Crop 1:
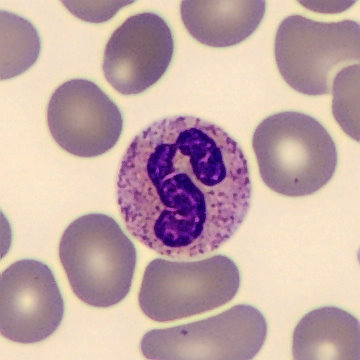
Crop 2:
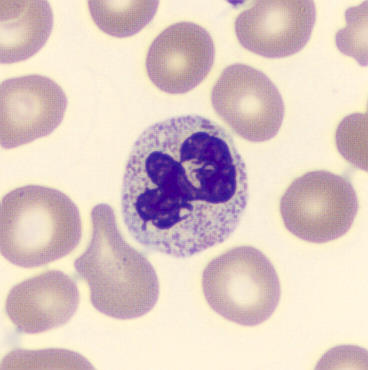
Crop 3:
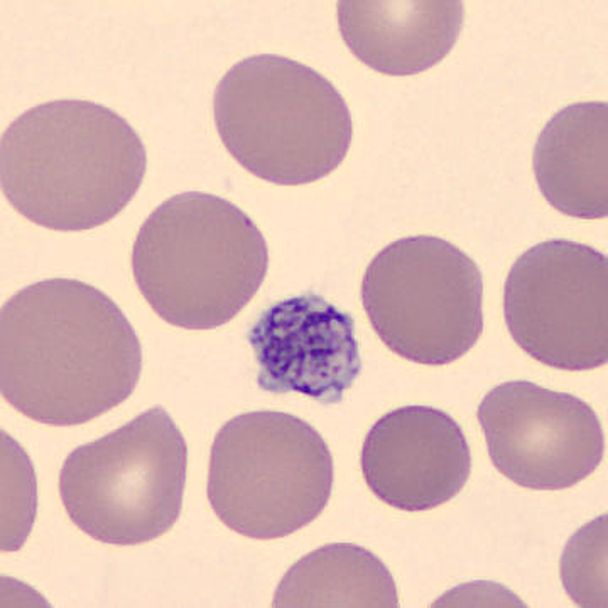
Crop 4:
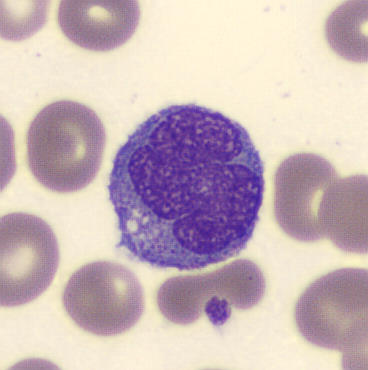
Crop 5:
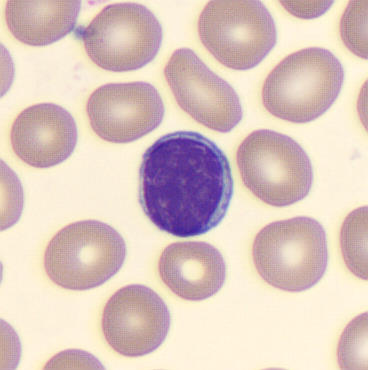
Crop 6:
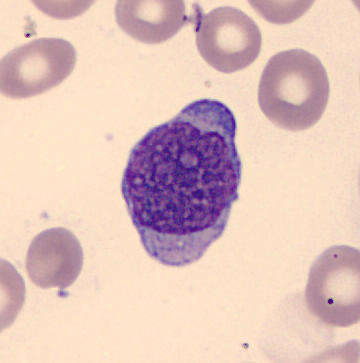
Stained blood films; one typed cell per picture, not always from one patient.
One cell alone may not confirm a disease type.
Crop 1: neutrophil
Crop 2: neutrophil
Crop 3: giant platelet
Crop 4: monocyte
Crop 5: chronic lymphocytic leukemia cell
Crop 6: lymphoblast